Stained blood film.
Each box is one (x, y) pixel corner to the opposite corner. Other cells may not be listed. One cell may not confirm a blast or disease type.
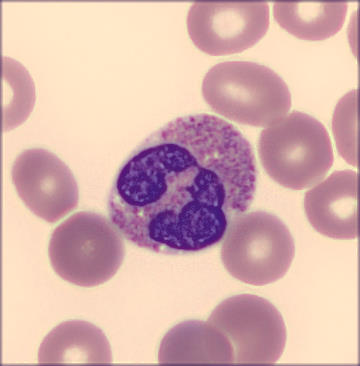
Eosinophil: (106, 114) to (257, 258)